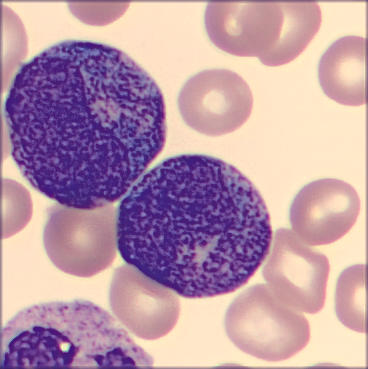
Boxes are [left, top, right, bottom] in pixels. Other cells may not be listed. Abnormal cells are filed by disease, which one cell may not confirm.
Stained blood film.
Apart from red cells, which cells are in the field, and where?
Promyelocyte: [4, 39, 171, 205]
Neutrophil: [6, 300, 146, 369]
Promyelocyte: [114, 152, 272, 299]
3 cells are marked: promyelocyte (2) and neutrophil (1).